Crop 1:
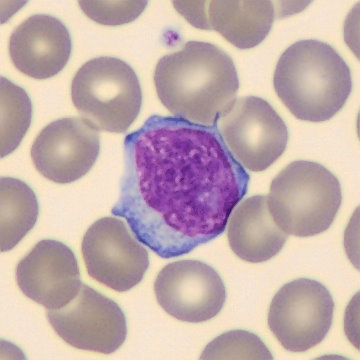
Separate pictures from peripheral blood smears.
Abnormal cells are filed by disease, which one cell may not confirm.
Hyperbasophilic/activated lymphocyte.
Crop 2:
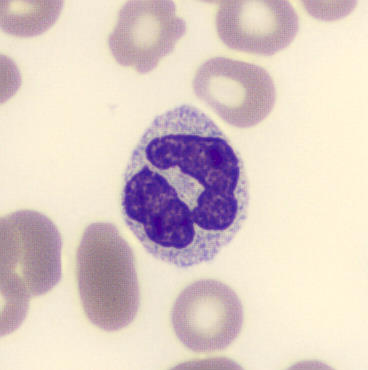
Neutrophil.
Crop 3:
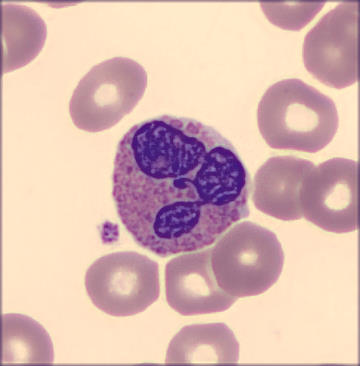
Eosinophil.